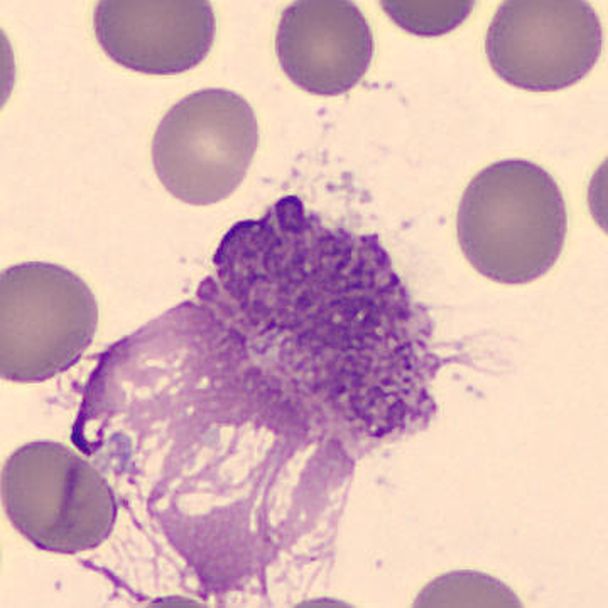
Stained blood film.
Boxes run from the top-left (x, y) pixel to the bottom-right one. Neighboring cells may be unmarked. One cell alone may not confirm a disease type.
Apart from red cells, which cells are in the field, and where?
Lysed cell: (58, 197) to (442, 598)